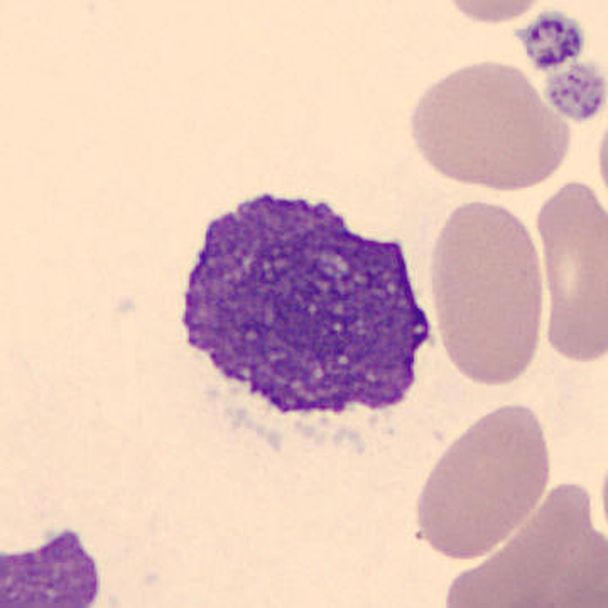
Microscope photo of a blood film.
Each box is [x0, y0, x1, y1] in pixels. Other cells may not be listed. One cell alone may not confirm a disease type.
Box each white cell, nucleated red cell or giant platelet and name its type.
Lysed cell: [179, 193, 428, 422]